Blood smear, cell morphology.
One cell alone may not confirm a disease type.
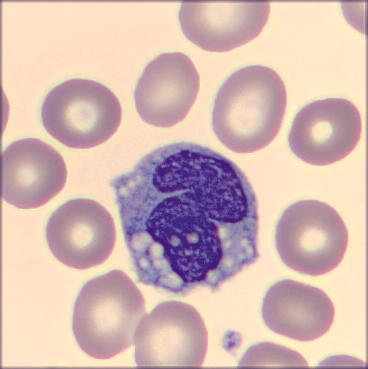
Monocyte.